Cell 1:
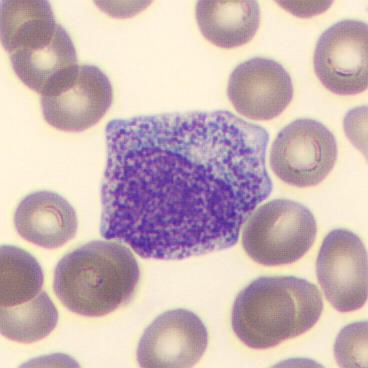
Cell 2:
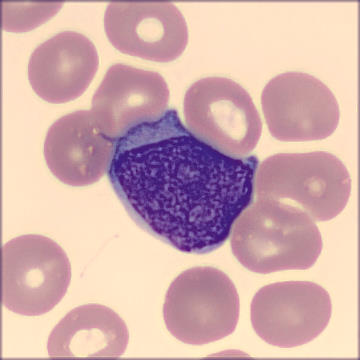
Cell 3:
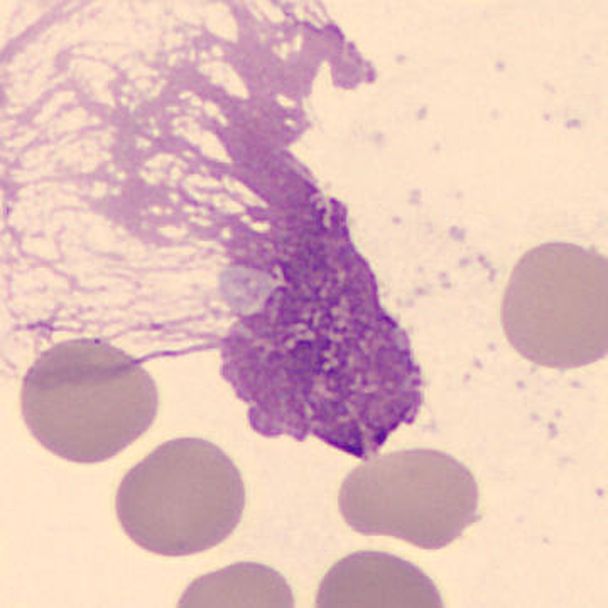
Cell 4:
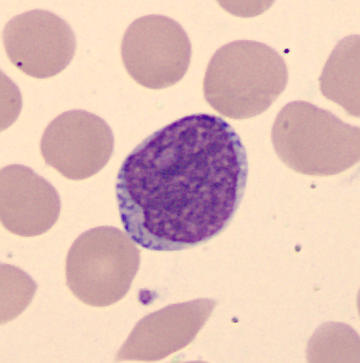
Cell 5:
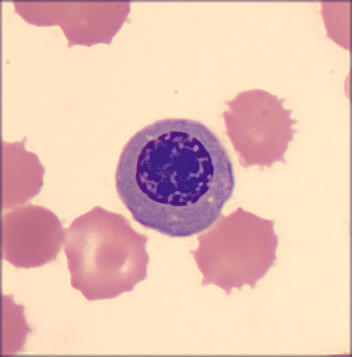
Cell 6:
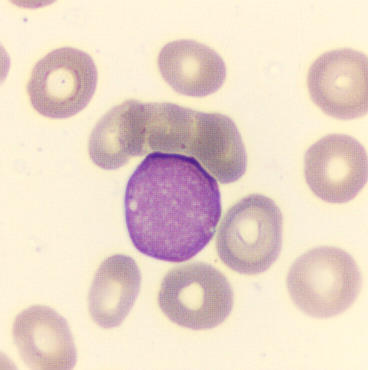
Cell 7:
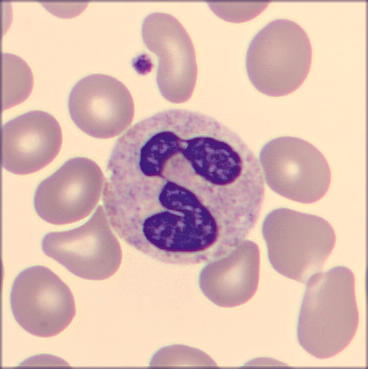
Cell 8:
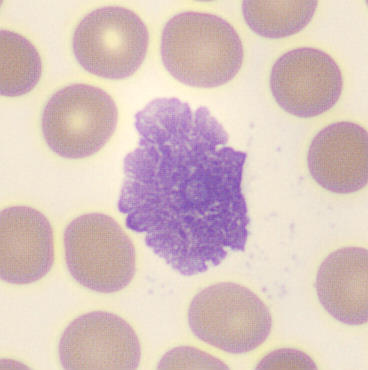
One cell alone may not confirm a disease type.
Separate pictures from peripheral blood smears.
Cell 1: promyelocyte
Cell 2: undifferentiated blast
Cell 3: lysed cell
Cell 4: mantle cell lymphoma cell
Cell 5: erythroblast
Cell 6: lymphoblast
Cell 7: neutrophil
Cell 8: lysed cell